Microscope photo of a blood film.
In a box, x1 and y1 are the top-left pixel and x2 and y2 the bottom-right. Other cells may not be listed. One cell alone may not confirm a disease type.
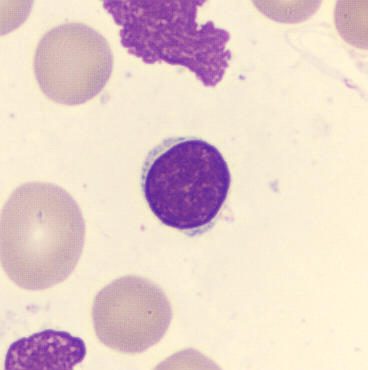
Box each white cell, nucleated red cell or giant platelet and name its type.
Lysed cell: x1=106 y1=0 x2=225 y2=102
Follicular lymphoma cell: x1=140 y1=134 x2=233 y2=238